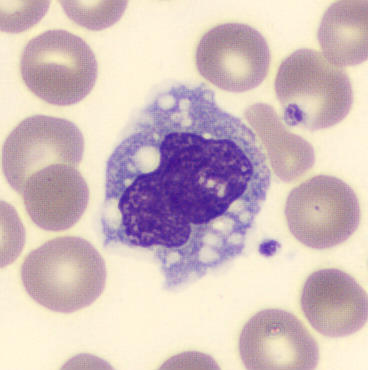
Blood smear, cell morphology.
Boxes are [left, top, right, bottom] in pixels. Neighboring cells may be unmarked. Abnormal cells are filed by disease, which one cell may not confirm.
Monocyte: [94, 80, 268, 295]